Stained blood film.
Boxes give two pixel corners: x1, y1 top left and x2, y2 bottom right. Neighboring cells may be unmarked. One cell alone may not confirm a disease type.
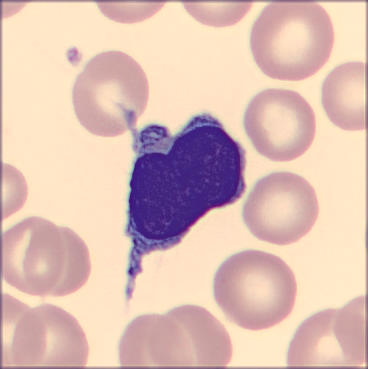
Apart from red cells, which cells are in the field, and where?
Sézary cell: x1=125 y1=111 x2=247 y2=252